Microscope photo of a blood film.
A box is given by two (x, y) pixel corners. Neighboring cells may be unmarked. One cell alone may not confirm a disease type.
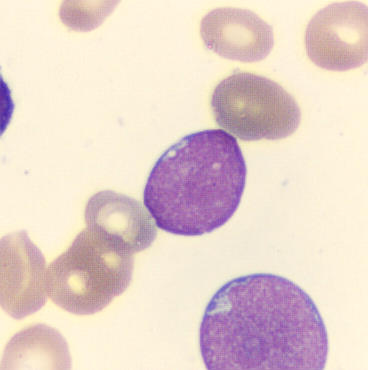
Lymphoblast: (140, 123)-(250, 239)
Lymphoblast: (197, 268)-(330, 369)